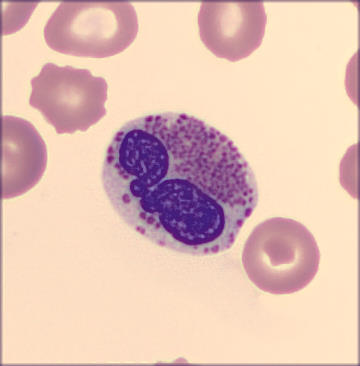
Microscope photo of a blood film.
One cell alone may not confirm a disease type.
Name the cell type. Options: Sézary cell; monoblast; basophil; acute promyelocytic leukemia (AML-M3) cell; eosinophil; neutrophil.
The cell is an eosinophil.